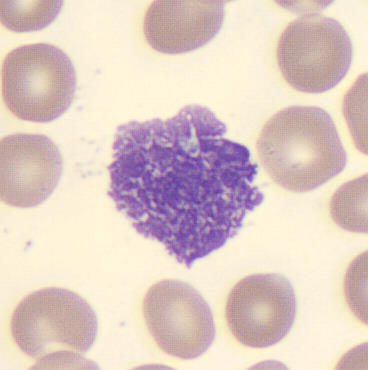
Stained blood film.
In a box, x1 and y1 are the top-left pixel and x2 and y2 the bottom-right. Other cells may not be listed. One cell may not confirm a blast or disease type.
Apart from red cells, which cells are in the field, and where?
Lysed cell: x1=105 y1=104 x2=265 y2=268